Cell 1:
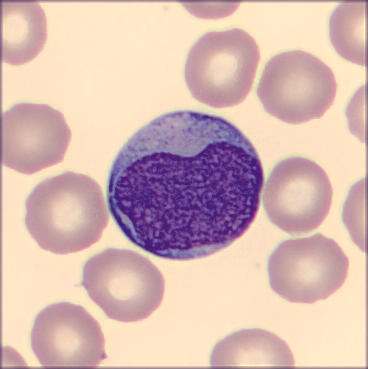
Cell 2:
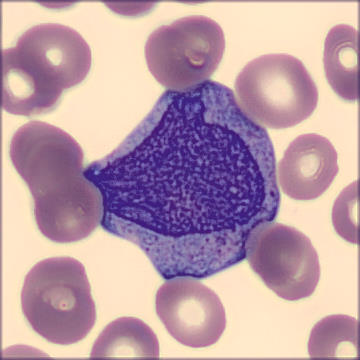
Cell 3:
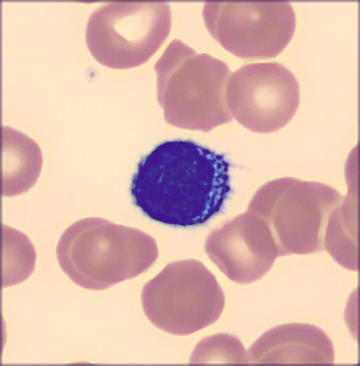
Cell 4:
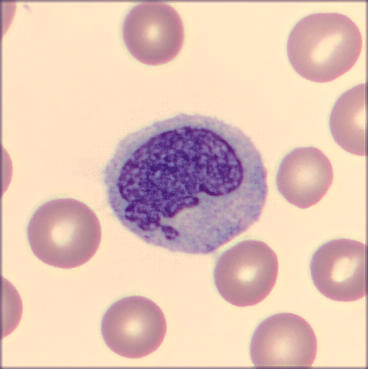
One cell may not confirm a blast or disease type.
Stained blood films; one typed cell per picture, not always from one patient.
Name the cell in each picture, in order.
Cell 1: myeloblast
Cell 2: acute promyelocytic leukemia (AML-M3) cell
Cell 3: lymphocyte
Cell 4: monocyte